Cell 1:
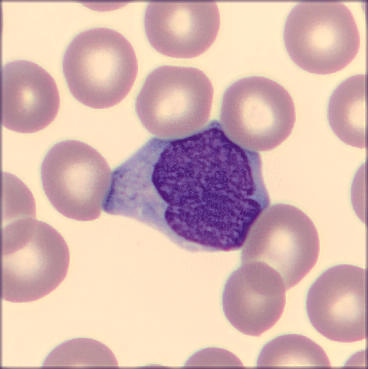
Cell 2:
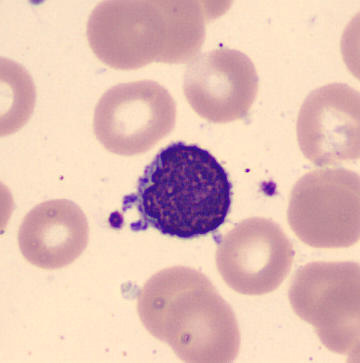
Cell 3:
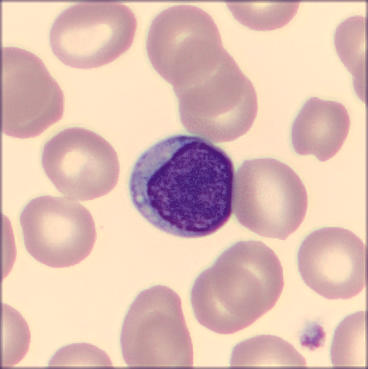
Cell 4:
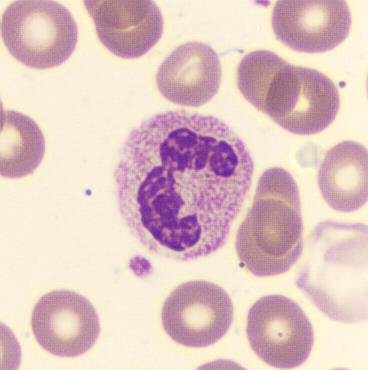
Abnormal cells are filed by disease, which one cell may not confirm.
Stained blood films; one typed cell per picture, not always from one patient.
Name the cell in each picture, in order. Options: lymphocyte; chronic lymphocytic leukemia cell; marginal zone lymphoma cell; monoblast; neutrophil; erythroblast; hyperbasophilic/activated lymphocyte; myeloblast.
Cell 1: hyperbasophilic/activated lymphocyte
Cell 2: lymphocyte
Cell 3: lymphocyte
Cell 4: neutrophil